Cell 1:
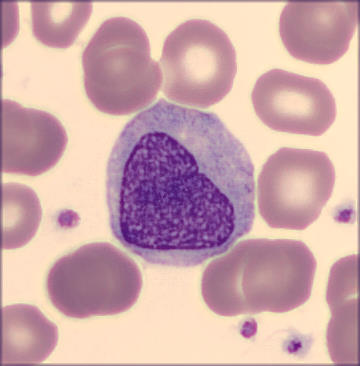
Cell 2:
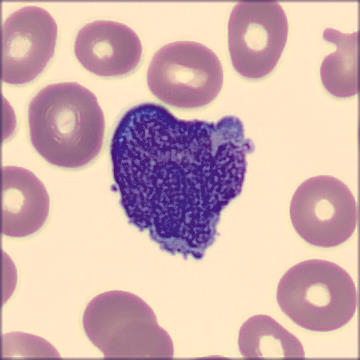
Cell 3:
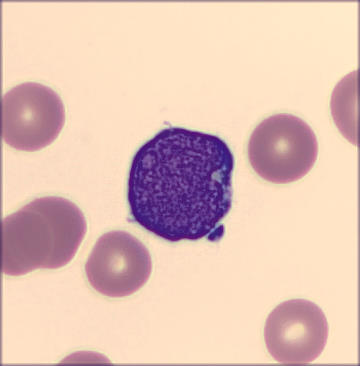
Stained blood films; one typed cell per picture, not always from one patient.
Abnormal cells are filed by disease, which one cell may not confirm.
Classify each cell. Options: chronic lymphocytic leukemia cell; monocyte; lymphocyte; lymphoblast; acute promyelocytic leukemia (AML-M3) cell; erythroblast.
Cell 1: monocyte
Cell 2: acute promyelocytic leukemia (AML-M3) cell
Cell 3: lymphoblast